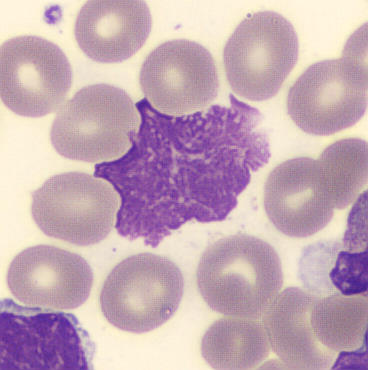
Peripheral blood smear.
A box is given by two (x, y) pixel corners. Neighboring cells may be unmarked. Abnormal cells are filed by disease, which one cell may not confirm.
(93, 95)-(271, 248): lysed cell